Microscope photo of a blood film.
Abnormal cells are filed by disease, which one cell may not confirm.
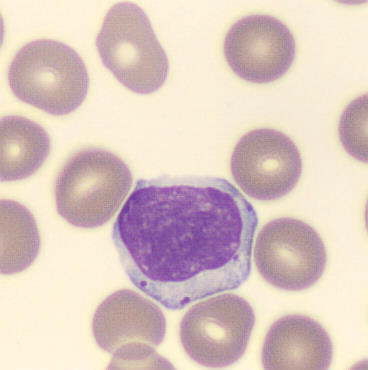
Large granular lymphocyte.